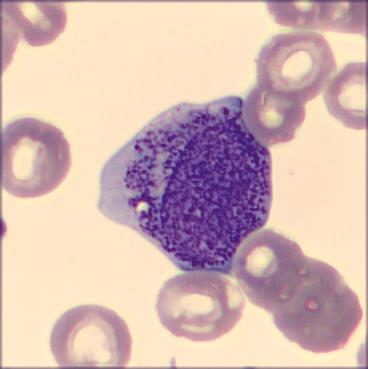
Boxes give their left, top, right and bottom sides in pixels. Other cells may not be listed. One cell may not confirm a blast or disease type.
Blood smear, cell morphology.
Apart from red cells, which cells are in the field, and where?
Myelocyte: left=96, top=97, right=275, bottom=276